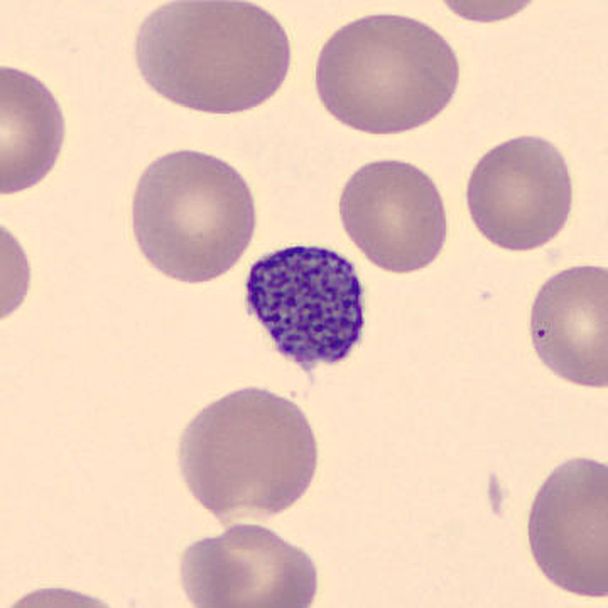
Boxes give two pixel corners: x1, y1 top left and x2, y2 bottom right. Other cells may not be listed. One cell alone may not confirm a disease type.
Microscope photo of a blood film.
x1=243 y1=243 x2=369 y2=370: giant platelet